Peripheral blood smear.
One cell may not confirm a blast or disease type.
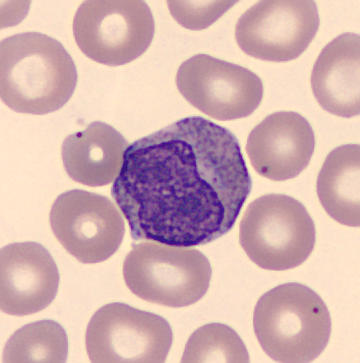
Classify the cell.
Metamyelocyte.